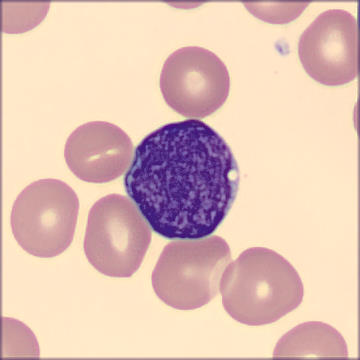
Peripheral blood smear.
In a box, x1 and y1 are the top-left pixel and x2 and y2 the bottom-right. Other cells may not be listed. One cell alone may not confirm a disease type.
x1=124 y1=118 x2=241 y2=239: undifferentiated blast